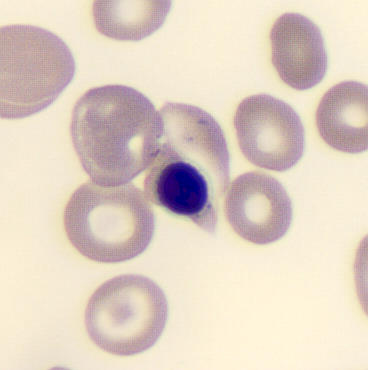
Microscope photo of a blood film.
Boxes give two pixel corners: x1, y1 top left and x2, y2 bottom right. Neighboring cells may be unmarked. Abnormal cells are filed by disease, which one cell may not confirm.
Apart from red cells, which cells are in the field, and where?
Erythroblast: x1=145 y1=98 x2=231 y2=233